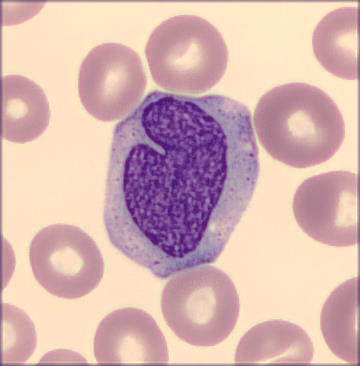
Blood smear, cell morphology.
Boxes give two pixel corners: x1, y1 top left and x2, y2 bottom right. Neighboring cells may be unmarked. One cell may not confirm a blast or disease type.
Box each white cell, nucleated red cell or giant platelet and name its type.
Monocyte: x1=102 y1=89 x2=258 y2=280